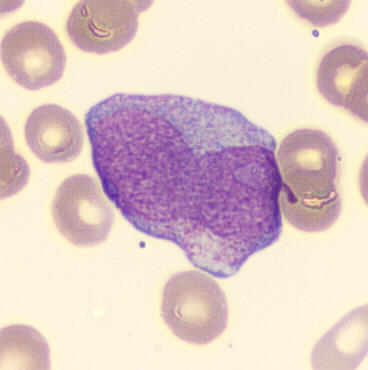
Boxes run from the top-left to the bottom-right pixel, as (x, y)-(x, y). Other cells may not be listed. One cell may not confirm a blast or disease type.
Stained blood film.
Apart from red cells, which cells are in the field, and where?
Acute promyelocytic leukemia (AML-M3) cell: (86, 86)-(286, 281)